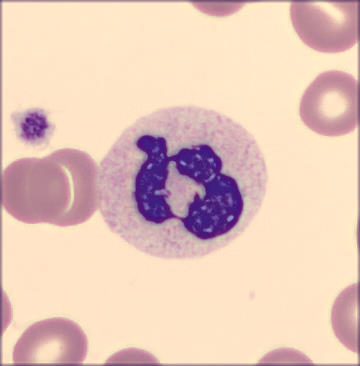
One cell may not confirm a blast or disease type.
Peripheral blood smear.
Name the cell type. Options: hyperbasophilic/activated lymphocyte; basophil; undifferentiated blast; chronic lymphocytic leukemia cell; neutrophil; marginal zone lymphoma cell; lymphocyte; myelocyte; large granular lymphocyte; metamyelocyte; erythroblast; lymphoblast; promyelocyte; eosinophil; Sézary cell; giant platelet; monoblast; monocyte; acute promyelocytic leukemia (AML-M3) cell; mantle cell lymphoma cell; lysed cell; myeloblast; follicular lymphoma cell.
Neutrophil.